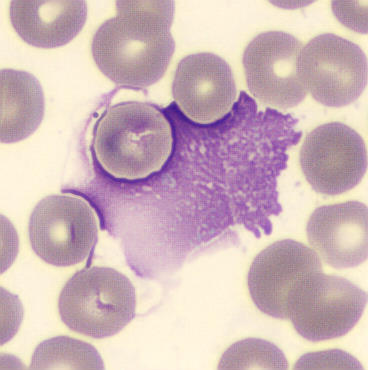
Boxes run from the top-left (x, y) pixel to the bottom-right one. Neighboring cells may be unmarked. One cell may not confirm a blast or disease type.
Blood smear, cell morphology.
Lysed cell: (86, 95) to (296, 274)